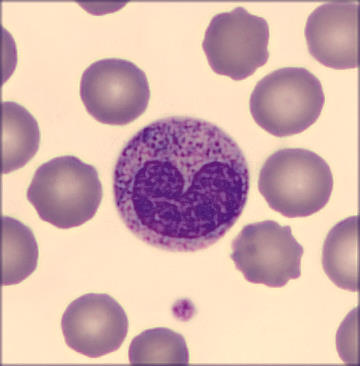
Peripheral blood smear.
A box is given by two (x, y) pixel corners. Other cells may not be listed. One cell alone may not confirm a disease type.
(110, 114)-(251, 256): metamyelocyte